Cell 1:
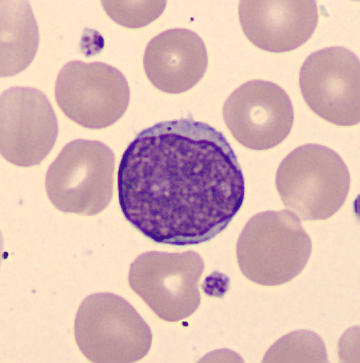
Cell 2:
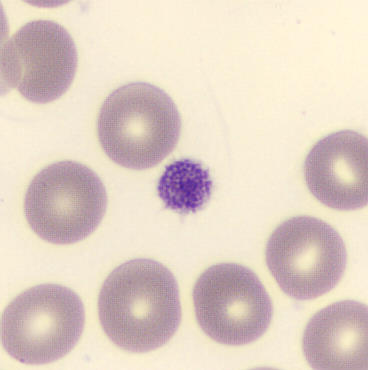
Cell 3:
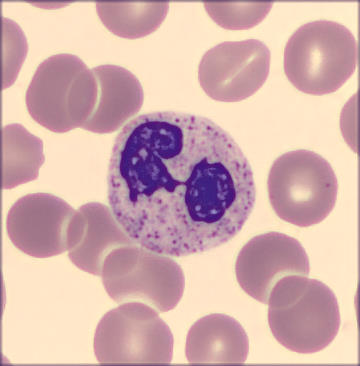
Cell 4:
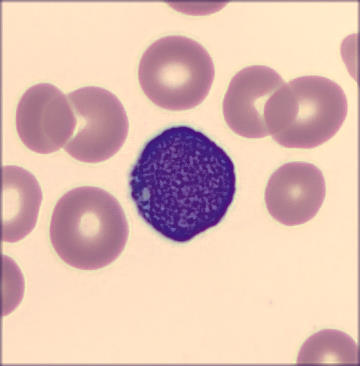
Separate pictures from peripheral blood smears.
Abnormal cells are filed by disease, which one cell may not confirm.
Cell 1: mantle cell lymphoma cell
Cell 2: giant platelet
Cell 3: neutrophil
Cell 4: lymphoblast